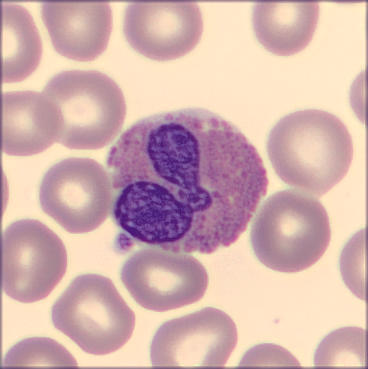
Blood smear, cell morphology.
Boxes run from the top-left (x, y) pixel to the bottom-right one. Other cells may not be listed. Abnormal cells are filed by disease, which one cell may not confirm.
(105, 104) to (267, 256): eosinophil